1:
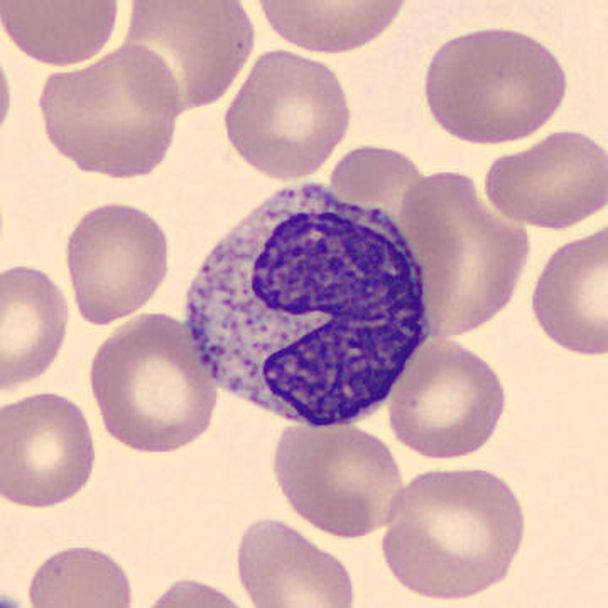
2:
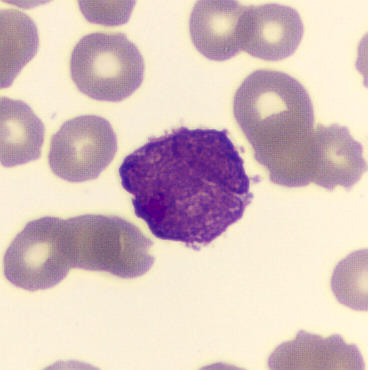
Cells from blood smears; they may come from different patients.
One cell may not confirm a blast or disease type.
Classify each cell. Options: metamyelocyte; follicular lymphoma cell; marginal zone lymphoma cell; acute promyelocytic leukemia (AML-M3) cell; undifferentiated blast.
1: metamyelocyte
2: acute promyelocytic leukemia (AML-M3) cell